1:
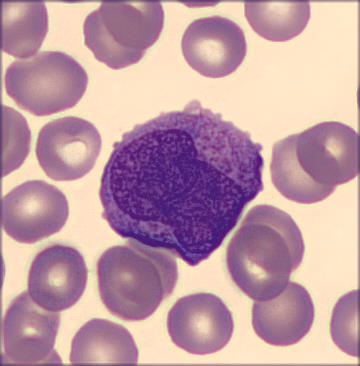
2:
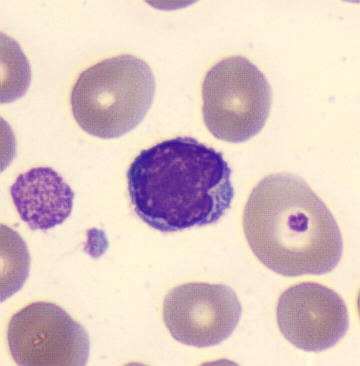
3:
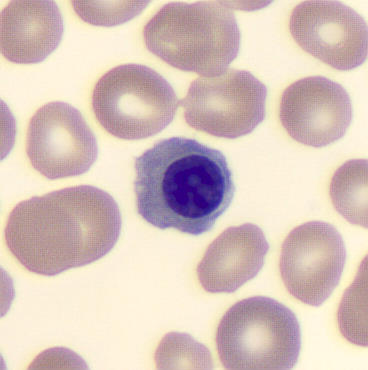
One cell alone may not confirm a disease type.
Cells from blood smears; they may come from different patients.
1: acute promyelocytic leukemia (AML-M3) cell
2: lymphocyte
3: erythroblast